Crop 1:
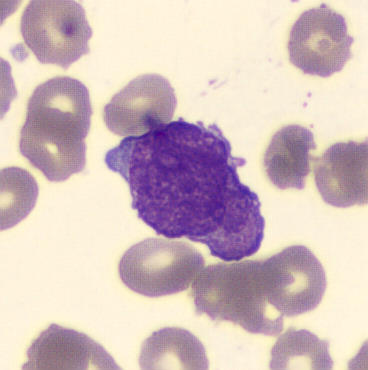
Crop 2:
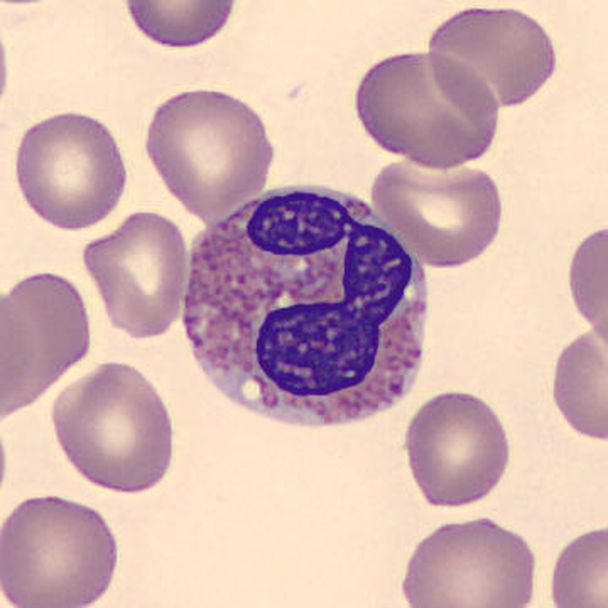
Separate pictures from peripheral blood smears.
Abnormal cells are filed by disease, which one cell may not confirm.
Crop 1: acute promyelocytic leukemia (AML-M3) cell
Crop 2: eosinophil